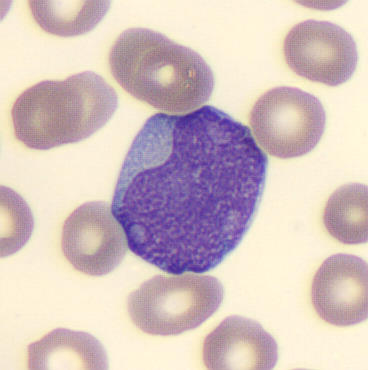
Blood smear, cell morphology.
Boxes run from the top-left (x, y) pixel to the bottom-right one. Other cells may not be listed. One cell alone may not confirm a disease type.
Myeloblast: (110, 100) to (269, 277)